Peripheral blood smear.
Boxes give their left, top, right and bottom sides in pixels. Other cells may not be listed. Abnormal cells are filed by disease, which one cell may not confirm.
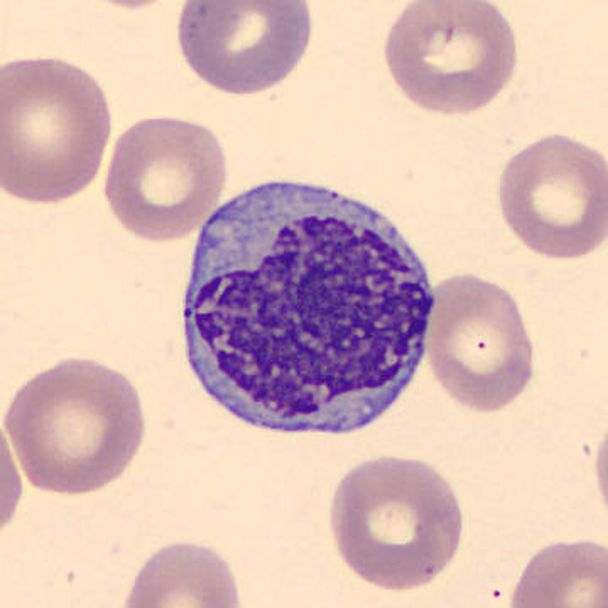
Monoblast: left=180, top=178, right=436, bottom=436